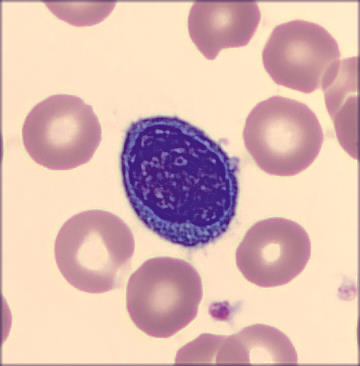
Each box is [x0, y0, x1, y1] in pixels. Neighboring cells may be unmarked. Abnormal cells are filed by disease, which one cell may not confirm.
Stained blood film.
[118, 114, 241, 248]: hyperbasophilic/activated lymphocyte